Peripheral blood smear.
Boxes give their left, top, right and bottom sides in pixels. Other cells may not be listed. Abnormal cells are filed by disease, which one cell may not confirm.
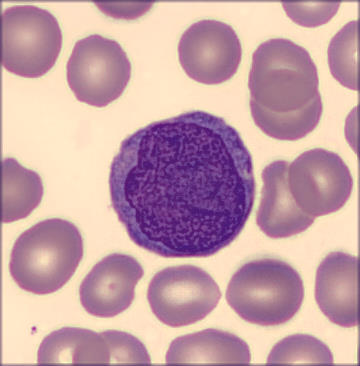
Acute promyelocytic leukemia (AML-M3) cell: left=107, top=109, right=258, bottom=259